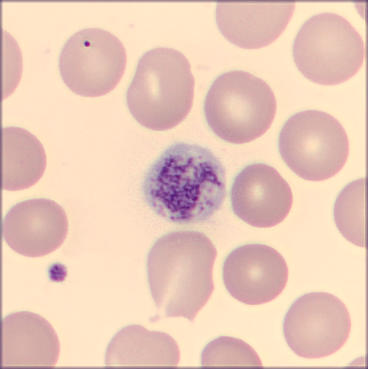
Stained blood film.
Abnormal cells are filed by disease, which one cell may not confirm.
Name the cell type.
This is a giant platelet.